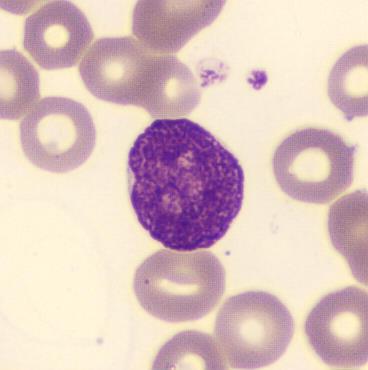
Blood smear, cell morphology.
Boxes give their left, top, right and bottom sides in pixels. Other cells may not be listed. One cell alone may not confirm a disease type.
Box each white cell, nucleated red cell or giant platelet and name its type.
Myeloblast: left=124, top=116, right=248, bottom=252